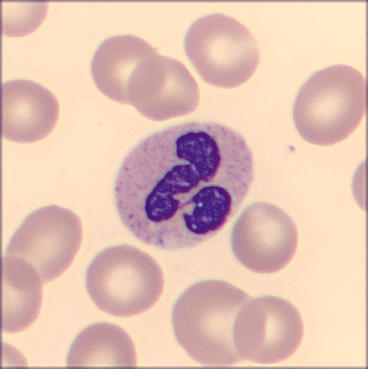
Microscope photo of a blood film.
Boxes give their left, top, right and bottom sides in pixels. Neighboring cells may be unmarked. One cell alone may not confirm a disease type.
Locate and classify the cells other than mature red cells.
Neutrophil: left=112, top=119, right=253, bottom=253